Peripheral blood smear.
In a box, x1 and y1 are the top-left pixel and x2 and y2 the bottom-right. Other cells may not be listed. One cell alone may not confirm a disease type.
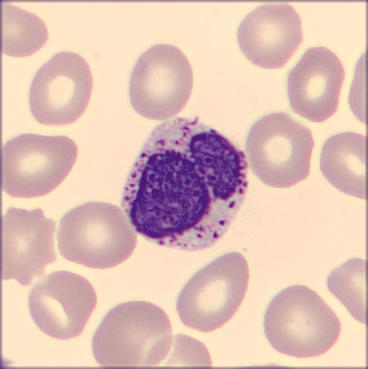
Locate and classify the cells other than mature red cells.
Basophil: x1=121 y1=115 x2=250 y2=252